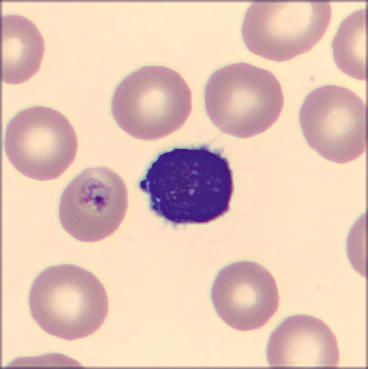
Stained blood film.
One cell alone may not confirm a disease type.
Chronic lymphocytic leukemia cell.